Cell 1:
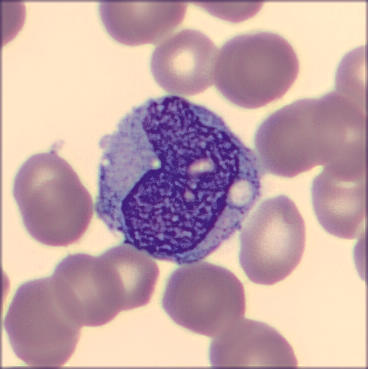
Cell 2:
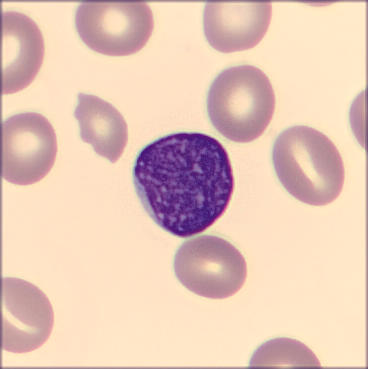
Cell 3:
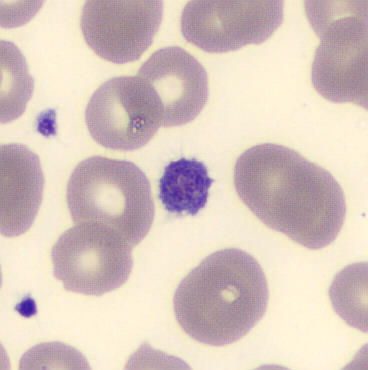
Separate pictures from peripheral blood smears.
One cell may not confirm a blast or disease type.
Cell 1: monocyte
Cell 2: lymphoblast
Cell 3: giant platelet